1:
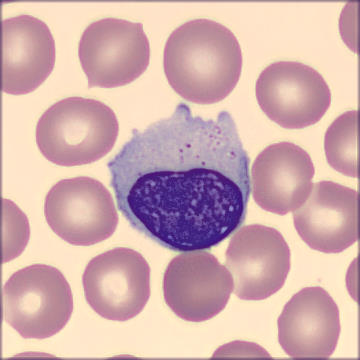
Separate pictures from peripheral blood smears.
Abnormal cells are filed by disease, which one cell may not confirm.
Large granular lymphocyte.
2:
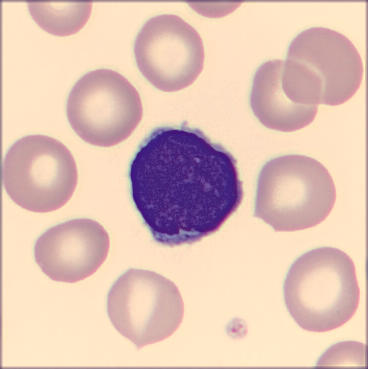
Sézary cell.
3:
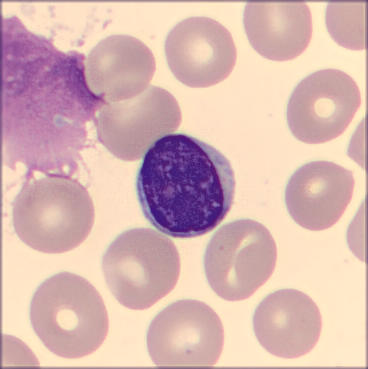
Chronic lymphocytic leukemia cell.
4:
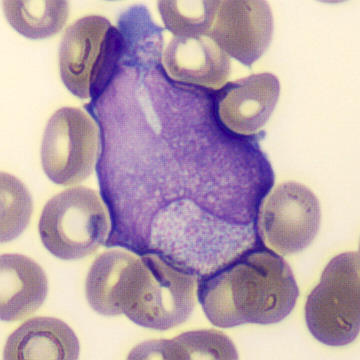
Acute promyelocytic leukemia (AML-M3) cell.
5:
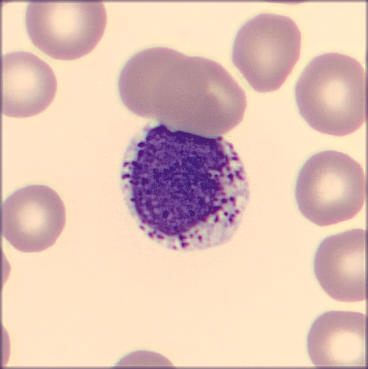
Basophil.
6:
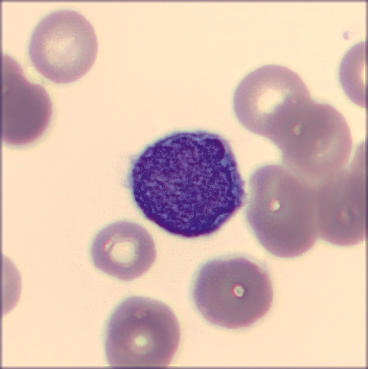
Undifferentiated blast.